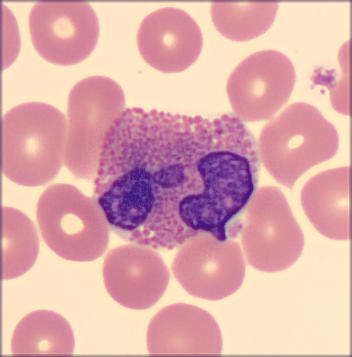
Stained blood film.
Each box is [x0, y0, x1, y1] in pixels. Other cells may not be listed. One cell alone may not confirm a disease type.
Eosinophil: [92, 103, 261, 250]